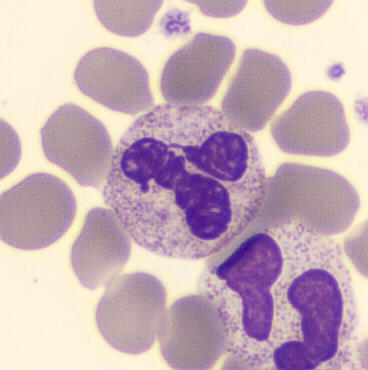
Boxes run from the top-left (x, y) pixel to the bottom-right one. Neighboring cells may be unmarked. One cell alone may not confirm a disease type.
Microscope photo of a blood film.
Neutrophil: (98, 103) to (260, 262)